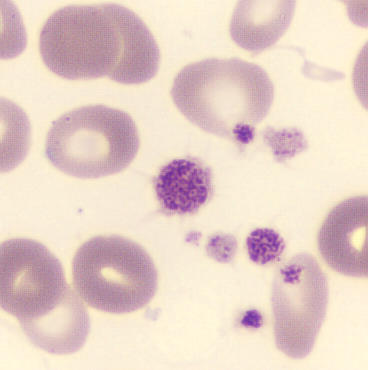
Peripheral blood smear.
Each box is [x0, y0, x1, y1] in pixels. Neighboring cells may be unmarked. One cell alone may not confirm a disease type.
Giant platelet: [146, 145, 223, 215]